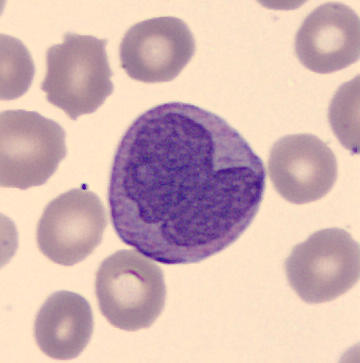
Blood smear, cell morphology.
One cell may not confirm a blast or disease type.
Cell type: acute promyelocytic leukemia (AML-M3) cell.